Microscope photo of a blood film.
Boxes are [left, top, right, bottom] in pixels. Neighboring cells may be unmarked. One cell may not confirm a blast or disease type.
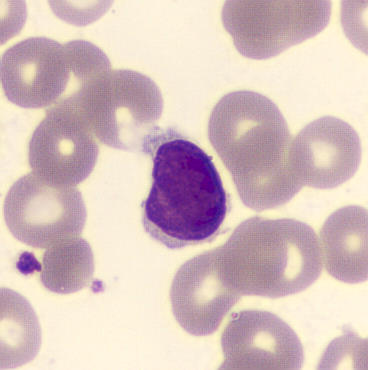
Sézary cell: [139, 126, 229, 250]